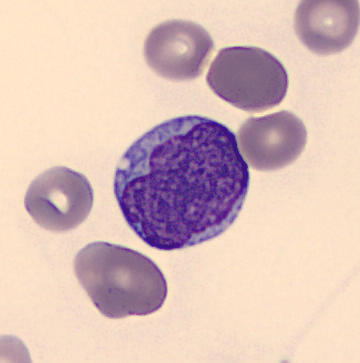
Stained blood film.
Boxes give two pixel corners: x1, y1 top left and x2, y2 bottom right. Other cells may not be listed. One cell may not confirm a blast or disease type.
x1=111 y1=114 x2=251 y2=254: lymphoblast